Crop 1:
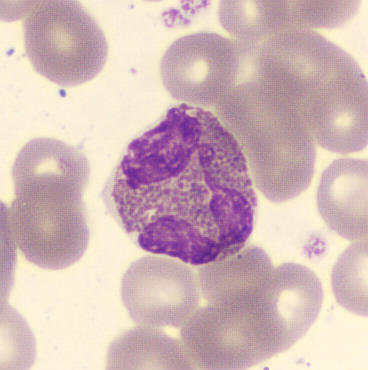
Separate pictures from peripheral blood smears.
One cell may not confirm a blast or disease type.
Eosinophil.
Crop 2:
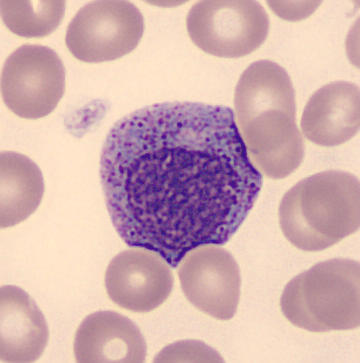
Promyelocyte.
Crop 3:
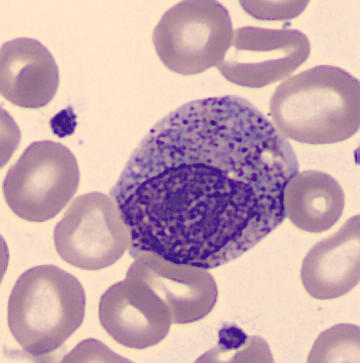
Promyelocyte.